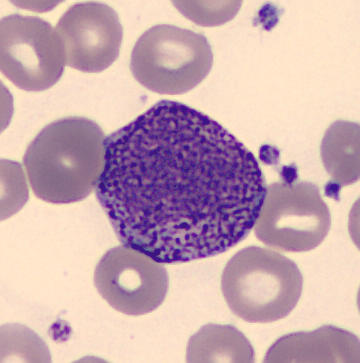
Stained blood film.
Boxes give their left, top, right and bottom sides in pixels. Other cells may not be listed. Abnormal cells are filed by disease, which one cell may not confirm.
left=93, top=99, right=264, bottom=266: promyelocyte